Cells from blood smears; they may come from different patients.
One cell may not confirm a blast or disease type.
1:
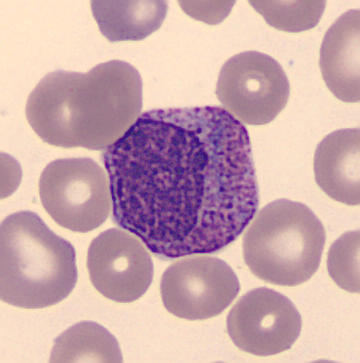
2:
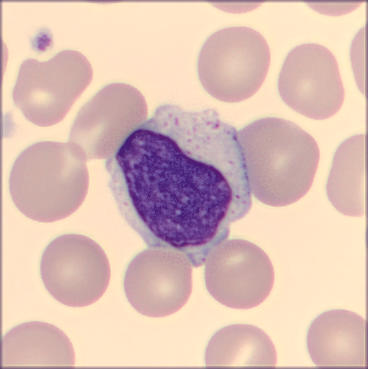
1: myelocyte
2: large granular lymphocyte